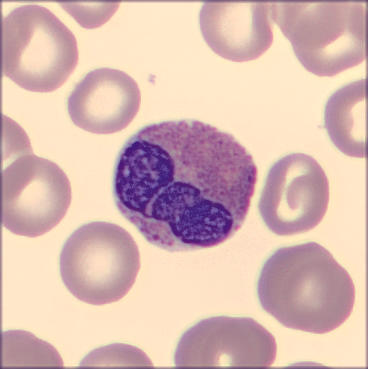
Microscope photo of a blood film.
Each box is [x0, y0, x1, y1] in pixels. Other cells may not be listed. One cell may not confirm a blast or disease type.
[109, 116, 256, 254]: eosinophil